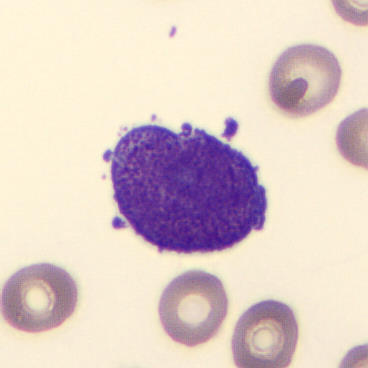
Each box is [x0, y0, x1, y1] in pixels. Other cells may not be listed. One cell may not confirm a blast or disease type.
Stained blood film.
Acute promyelocytic leukemia (AML-M3) cell: [106, 119, 271, 258]